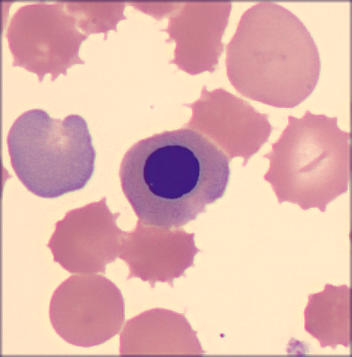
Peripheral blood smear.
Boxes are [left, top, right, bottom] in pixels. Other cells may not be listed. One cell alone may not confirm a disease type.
Erythroblast: [119, 127, 231, 229]